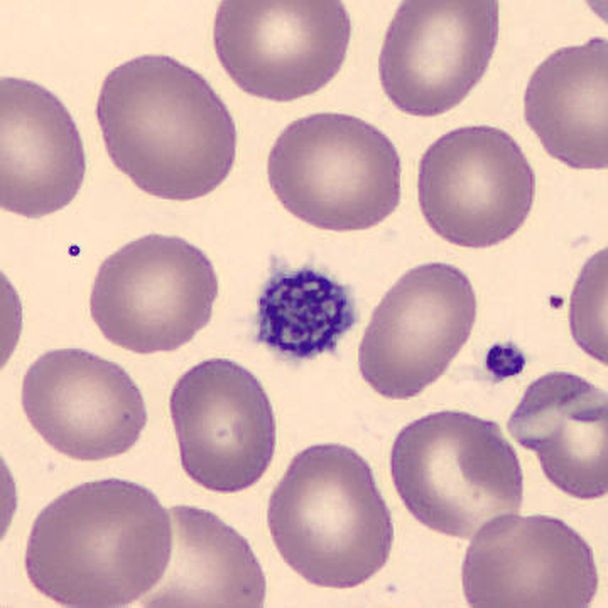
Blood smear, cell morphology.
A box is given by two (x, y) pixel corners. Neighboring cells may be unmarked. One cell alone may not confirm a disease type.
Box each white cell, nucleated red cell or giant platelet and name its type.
Giant platelet: (250, 256)-(362, 364)